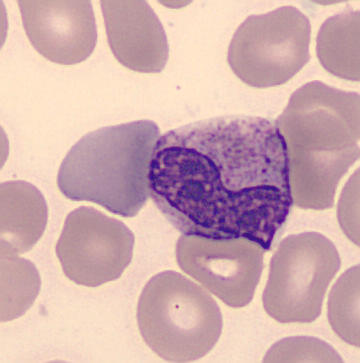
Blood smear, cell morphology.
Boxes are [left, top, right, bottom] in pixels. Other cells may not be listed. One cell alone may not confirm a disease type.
[145, 113, 293, 255]: metamyelocyte